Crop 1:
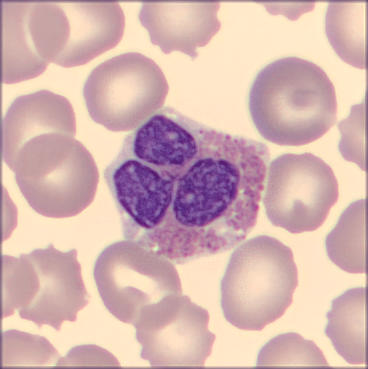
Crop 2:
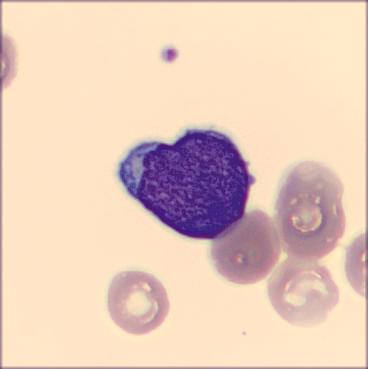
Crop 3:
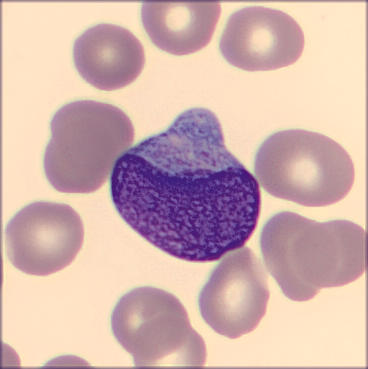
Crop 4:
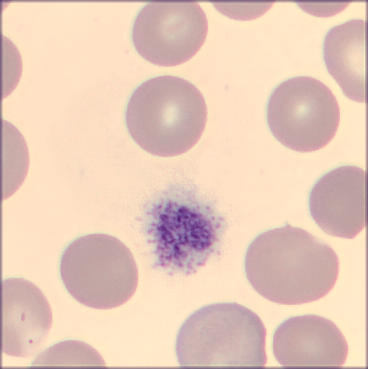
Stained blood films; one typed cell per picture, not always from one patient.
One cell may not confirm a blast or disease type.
Crop 1: eosinophil
Crop 2: lymphoblast
Crop 3: myeloblast
Crop 4: giant platelet